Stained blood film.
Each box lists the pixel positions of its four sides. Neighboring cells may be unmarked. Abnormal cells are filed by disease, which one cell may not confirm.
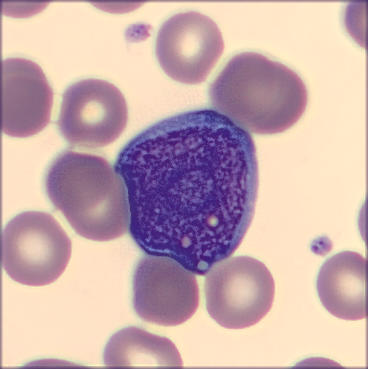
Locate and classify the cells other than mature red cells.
Lymphoblast: left=113, top=106, right=261, bottom=274